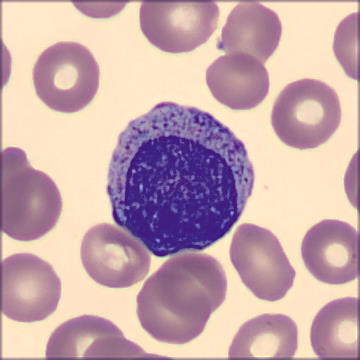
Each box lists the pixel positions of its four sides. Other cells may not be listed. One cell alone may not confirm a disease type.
Peripheral blood smear.
Acute promyelocytic leukemia (AML-M3) cell: left=105, top=99, right=256, bottom=257